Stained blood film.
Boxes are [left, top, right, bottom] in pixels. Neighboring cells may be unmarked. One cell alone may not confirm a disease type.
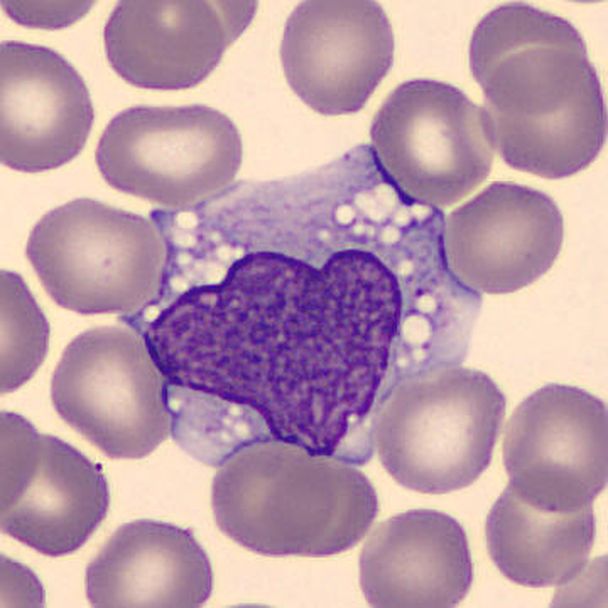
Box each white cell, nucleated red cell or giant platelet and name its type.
Monocyte: [142, 145, 474, 477]